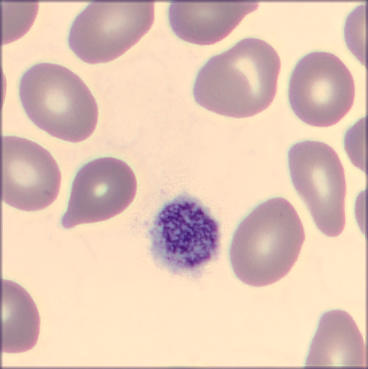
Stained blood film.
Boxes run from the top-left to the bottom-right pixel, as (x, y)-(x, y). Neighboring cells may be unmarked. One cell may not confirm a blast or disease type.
Giant platelet: (146, 194)-(221, 276)